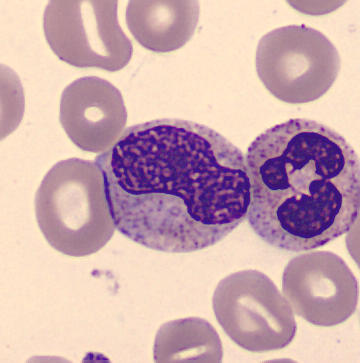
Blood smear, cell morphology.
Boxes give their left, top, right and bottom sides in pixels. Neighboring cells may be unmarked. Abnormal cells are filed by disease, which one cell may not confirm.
Metamyelocyte: left=98, top=116, right=249, bottom=255